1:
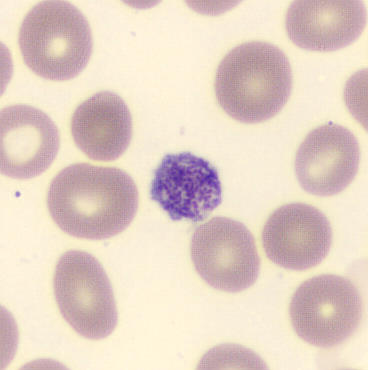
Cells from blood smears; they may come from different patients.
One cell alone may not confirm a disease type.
Giant platelet.
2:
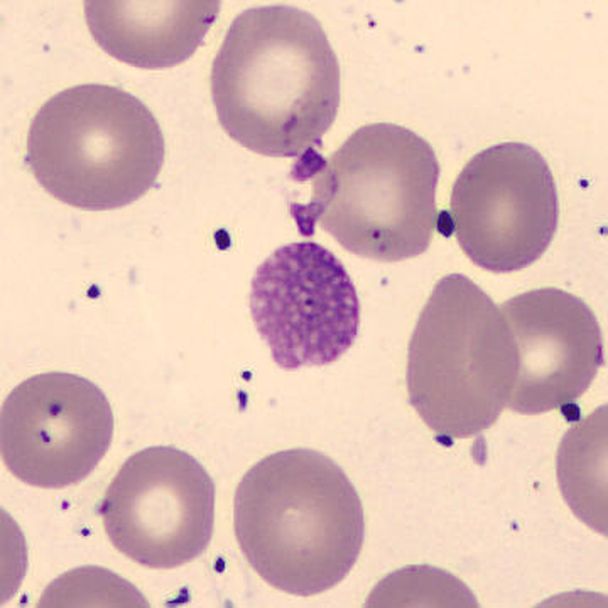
Giant platelet.